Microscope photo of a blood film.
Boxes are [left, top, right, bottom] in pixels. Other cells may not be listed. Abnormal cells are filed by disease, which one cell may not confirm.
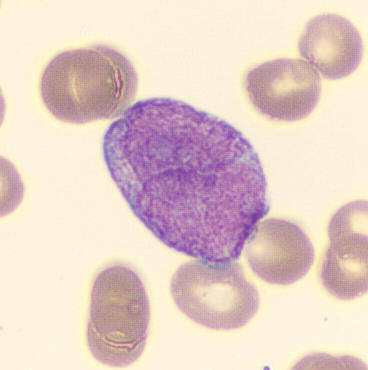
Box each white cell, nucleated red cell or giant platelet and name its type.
Acute promyelocytic leukemia (AML-M3) cell: [98, 94, 272, 267]